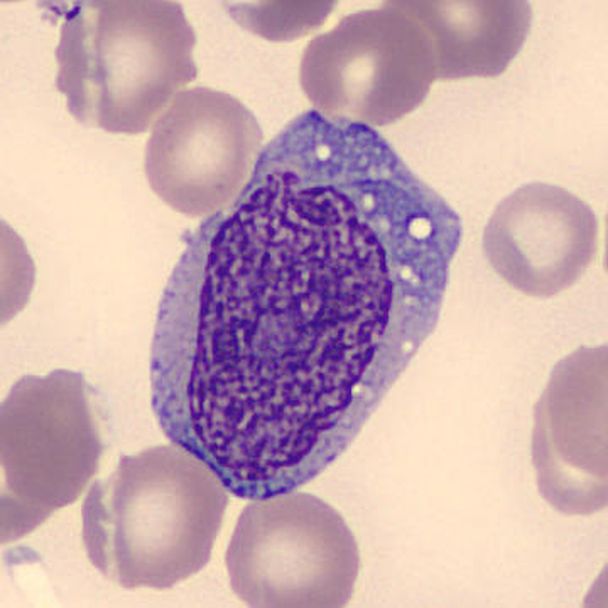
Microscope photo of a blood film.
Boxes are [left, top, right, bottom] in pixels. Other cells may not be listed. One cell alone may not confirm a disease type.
Monoblast: [149, 96, 463, 507]